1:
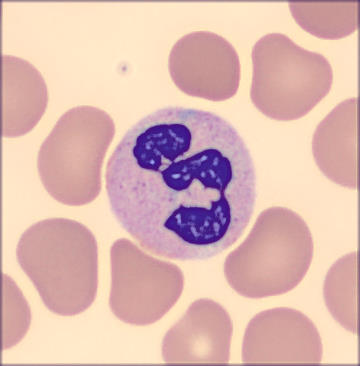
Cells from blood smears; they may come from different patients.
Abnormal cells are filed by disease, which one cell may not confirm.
Neutrophil.
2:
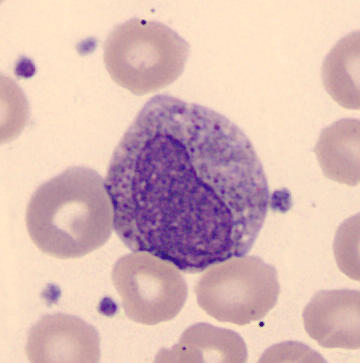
Myelocyte.
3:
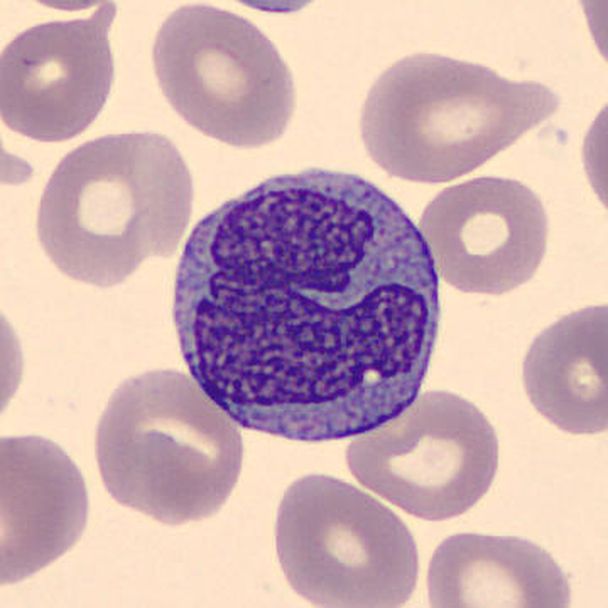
Monocyte.
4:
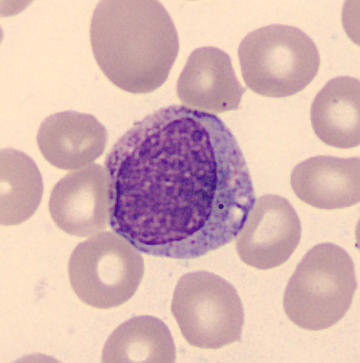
Myelocyte.
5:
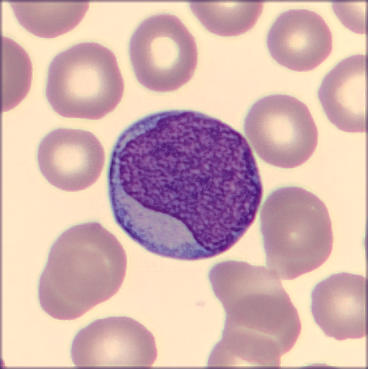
Myeloblast.
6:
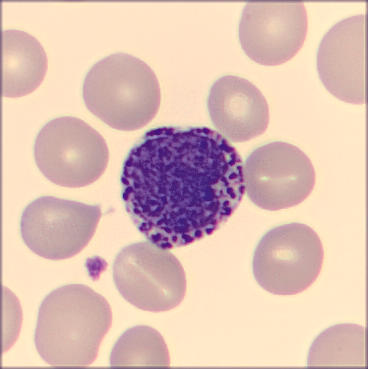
Basophil.